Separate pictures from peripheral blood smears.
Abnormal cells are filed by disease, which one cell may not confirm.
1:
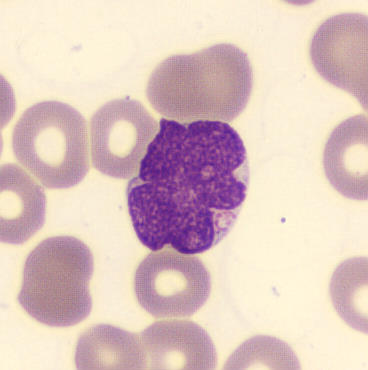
Myeloblast.
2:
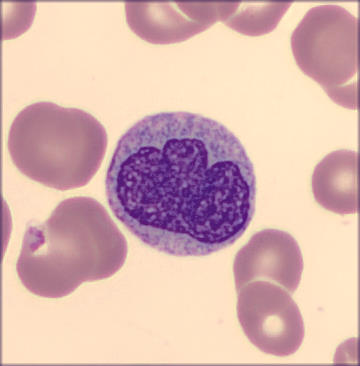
Monocyte.